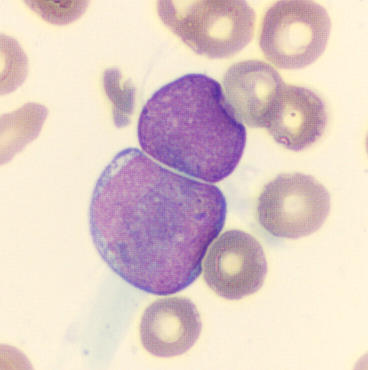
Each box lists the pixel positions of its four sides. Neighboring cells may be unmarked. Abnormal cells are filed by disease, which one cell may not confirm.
Microscope photo of a blood film.
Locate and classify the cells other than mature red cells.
Lymphoblast: left=85, top=146, right=229, bottom=297
Lymphoblast: left=135, top=69, right=247, bottom=183